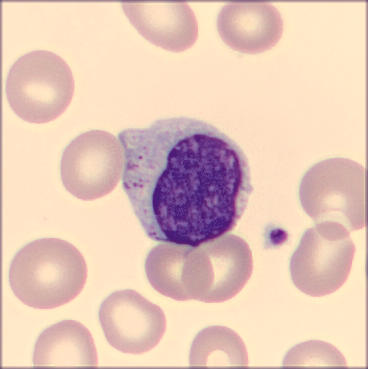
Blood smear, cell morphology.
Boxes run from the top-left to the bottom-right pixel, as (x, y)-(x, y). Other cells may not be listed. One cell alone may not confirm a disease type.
(118, 114)-(251, 247): large granular lymphocyte